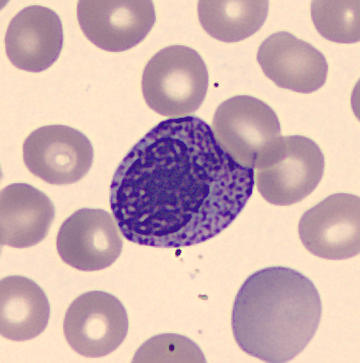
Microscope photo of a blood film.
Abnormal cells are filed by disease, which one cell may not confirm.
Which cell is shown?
Myelocyte.